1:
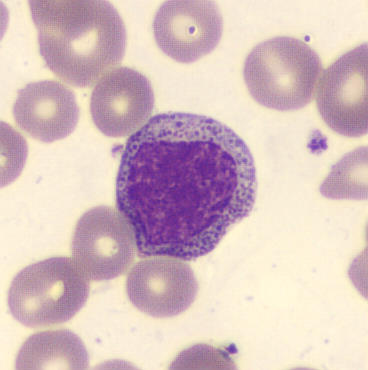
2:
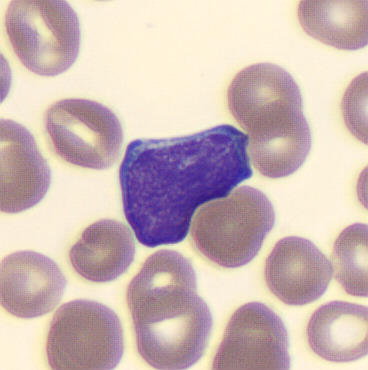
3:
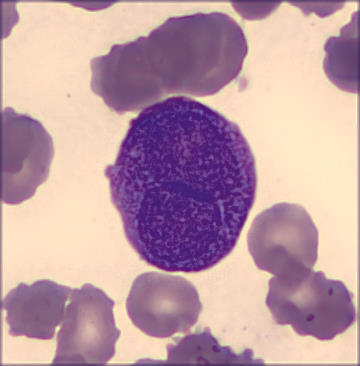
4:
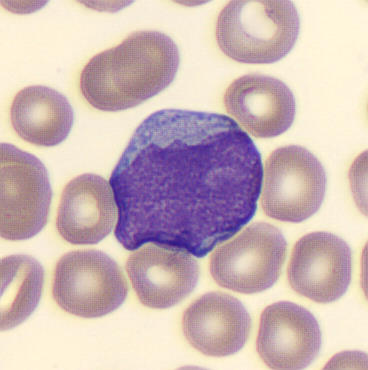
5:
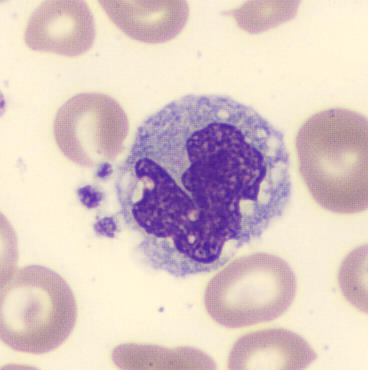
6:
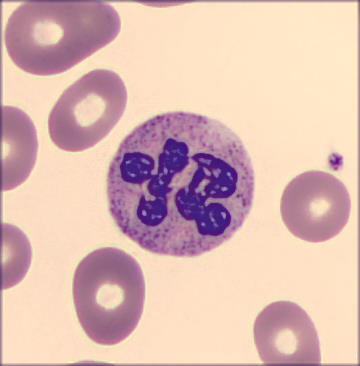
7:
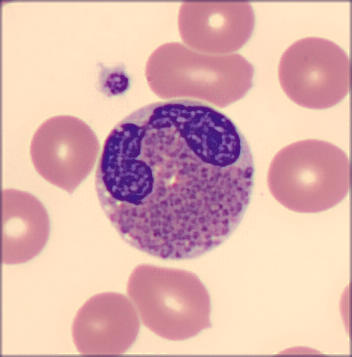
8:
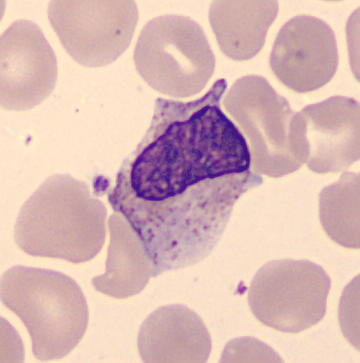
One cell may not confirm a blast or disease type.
Stained blood films; one typed cell per picture, not always from one patient.
1: myelocyte
2: undifferentiated blast
3: acute promyelocytic leukemia (AML-M3) cell
4: myeloblast
5: monocyte
6: neutrophil
7: eosinophil
8: metamyelocyte